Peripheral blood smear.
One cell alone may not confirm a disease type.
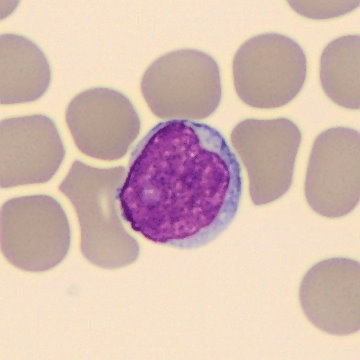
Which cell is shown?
This is a chronic lymphocytic leukemia cell.